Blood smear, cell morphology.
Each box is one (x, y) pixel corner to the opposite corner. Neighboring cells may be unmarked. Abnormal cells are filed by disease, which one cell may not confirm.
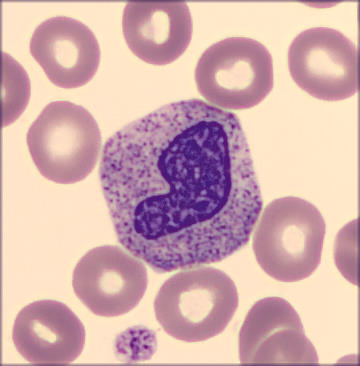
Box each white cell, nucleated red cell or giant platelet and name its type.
Neutrophil: (97, 97) to (262, 274)